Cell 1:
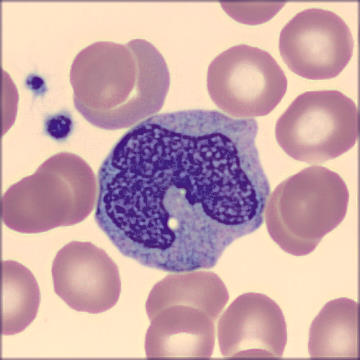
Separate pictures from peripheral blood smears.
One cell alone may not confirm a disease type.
Monocyte.
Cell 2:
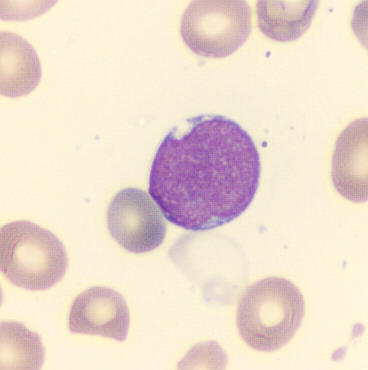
Lymphoblast.
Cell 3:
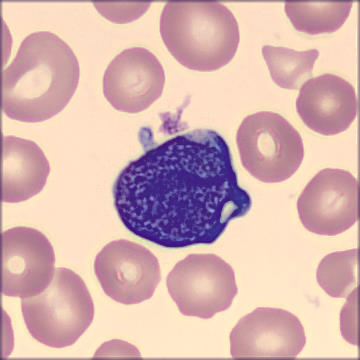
Lymphoblast.
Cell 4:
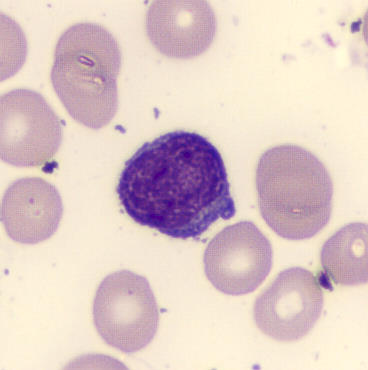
Lymphoblast.
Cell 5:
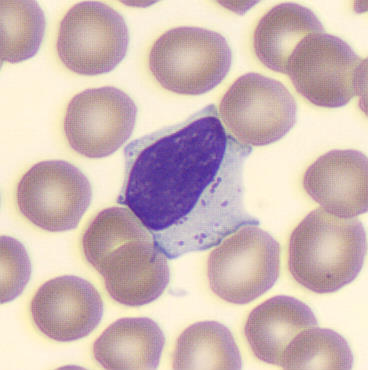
Large granular lymphocyte.
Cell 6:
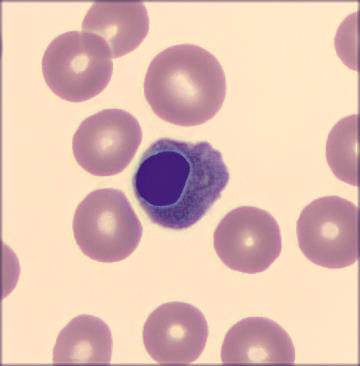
Erythroblast.